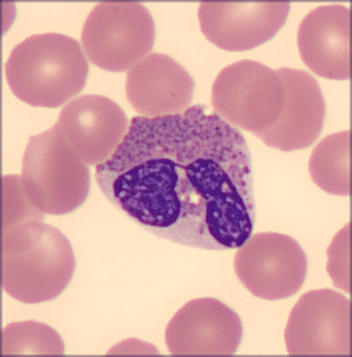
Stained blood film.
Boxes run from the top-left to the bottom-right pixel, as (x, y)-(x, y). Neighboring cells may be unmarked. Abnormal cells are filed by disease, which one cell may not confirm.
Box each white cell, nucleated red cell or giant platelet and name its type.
Eosinophil: (96, 102)-(258, 251)